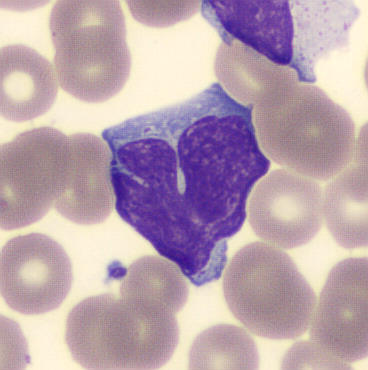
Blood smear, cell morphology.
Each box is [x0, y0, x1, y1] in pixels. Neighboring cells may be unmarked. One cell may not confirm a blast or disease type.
Hyperbasophilic/activated lymphocyte: [104, 86, 268, 287]